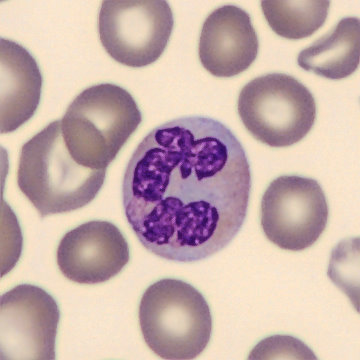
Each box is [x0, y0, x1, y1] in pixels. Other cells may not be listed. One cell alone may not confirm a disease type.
Peripheral blood smear.
[120, 113, 254, 265]: neutrophil